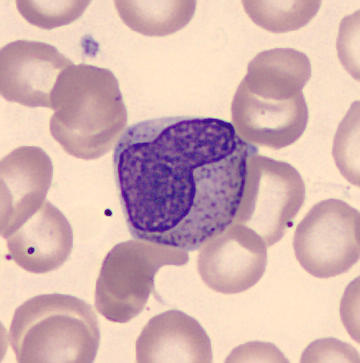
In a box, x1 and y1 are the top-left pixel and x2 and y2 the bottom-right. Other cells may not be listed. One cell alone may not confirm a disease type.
Microscope photo of a blood film.
Metamyelocyte: x1=111 y1=114 x2=258 y2=254